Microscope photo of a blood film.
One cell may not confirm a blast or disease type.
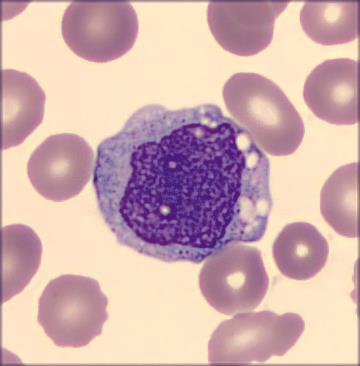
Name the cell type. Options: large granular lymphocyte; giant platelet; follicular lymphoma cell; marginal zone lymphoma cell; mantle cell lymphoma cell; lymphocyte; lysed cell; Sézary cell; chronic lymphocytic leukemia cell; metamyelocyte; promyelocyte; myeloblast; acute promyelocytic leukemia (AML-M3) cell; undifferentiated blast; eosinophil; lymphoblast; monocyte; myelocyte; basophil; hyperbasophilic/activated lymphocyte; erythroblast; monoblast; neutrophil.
This is a monocyte.